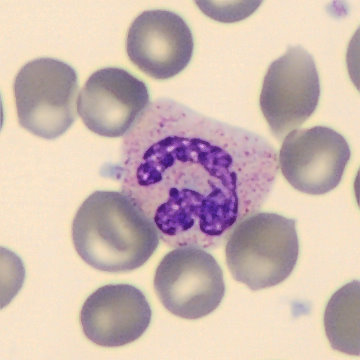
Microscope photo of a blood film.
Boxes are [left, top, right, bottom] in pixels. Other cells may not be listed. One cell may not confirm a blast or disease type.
Neutrophil: [117, 97, 277, 253]